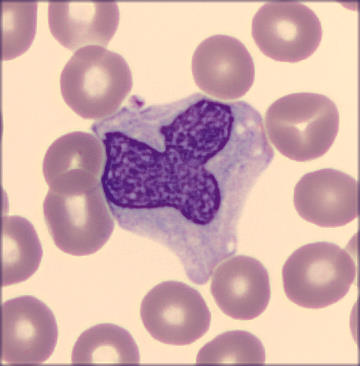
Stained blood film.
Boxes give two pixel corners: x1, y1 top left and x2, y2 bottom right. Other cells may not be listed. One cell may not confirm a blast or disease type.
x1=93 y1=91 x2=269 y2=285: monocyte